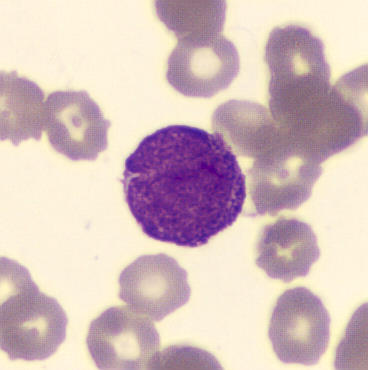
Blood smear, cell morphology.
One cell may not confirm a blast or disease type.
The cell is an acute promyelocytic leukemia (AML-M3) cell.